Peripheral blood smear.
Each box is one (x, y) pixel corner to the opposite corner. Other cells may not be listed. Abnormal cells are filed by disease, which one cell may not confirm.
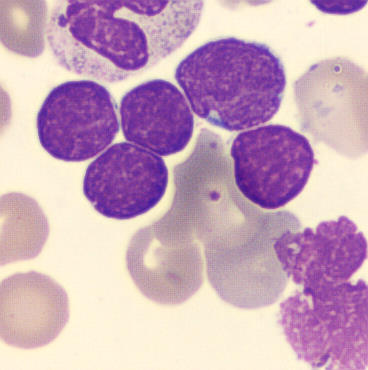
(22, 82) to (114, 187): follicular lymphoma cell
(80, 140) to (170, 217): follicular lymphoma cell
(175, 34) to (285, 130): follicular lymphoma cell
(220, 116) to (368, 200): follicular lymphoma cell
(273, 221) to (368, 370): lysed cell
5 cells are marked: follicular lymphoma cell (4) and lysed cell (1).